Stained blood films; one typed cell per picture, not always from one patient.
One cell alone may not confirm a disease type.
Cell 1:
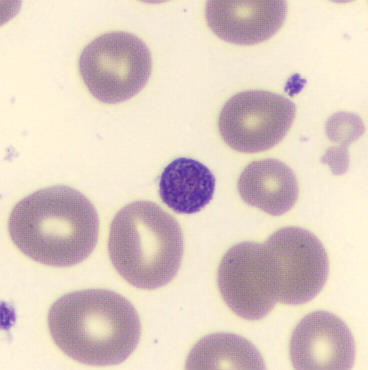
Giant platelet.
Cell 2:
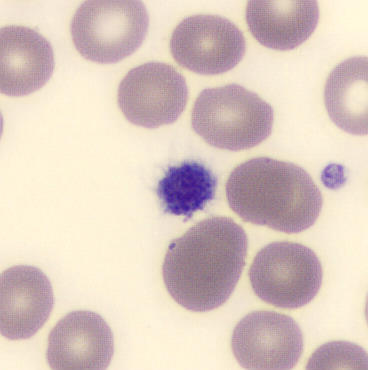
Giant platelet.
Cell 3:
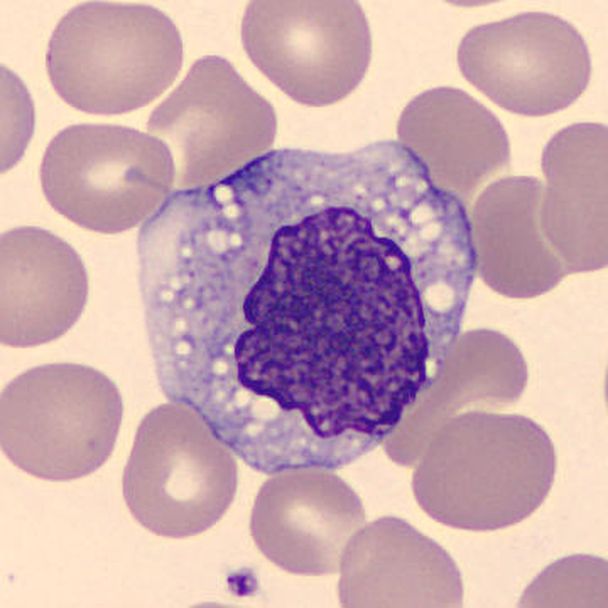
Monocyte.
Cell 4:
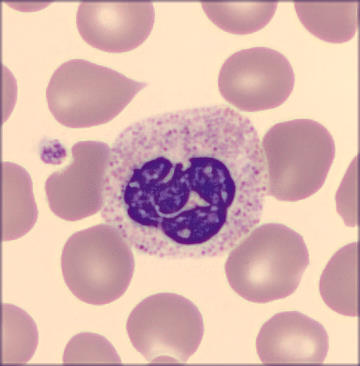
Neutrophil.